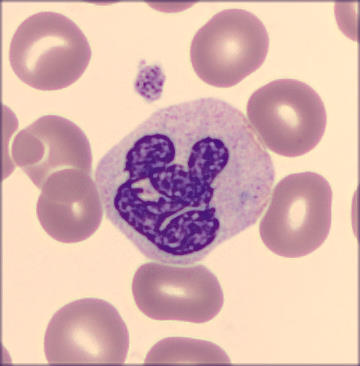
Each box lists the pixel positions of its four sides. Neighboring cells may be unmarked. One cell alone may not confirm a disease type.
Stained blood film.
Neutrophil: left=94, top=96, right=275, bottom=268